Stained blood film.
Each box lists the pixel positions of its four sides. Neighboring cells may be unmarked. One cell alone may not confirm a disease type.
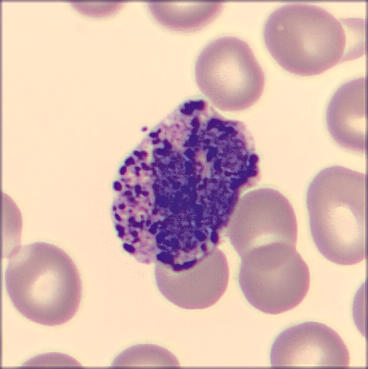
Basophil: left=106, top=99, right=259, bottom=280